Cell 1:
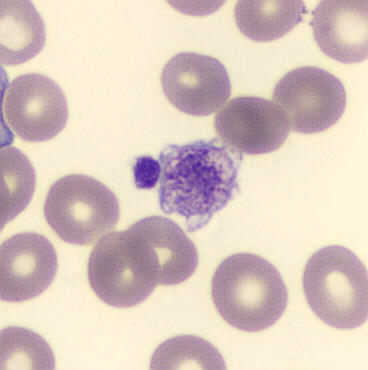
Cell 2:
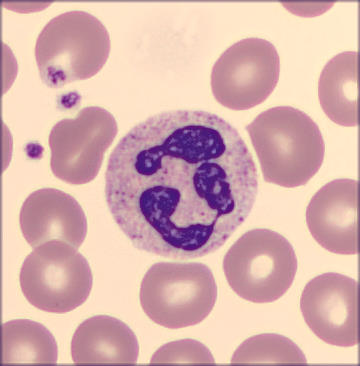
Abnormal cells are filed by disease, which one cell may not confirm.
Cells from blood smears; they may come from different patients.
Cell 1: giant platelet
Cell 2: neutrophil